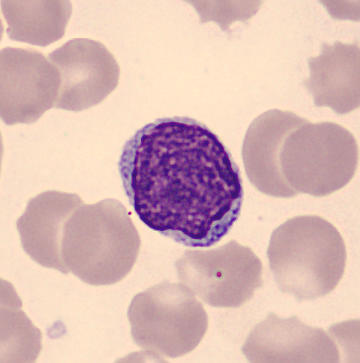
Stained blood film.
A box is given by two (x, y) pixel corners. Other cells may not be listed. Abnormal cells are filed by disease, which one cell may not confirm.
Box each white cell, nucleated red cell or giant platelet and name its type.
Lymphocyte: (117, 116)-(244, 249)